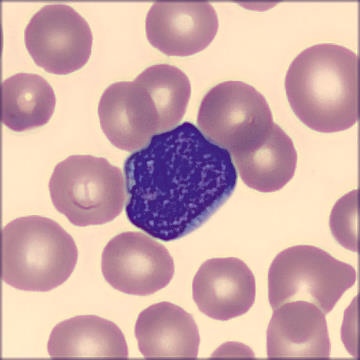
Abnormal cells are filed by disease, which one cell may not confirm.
Peripheral blood smear.
Lymphoblast.